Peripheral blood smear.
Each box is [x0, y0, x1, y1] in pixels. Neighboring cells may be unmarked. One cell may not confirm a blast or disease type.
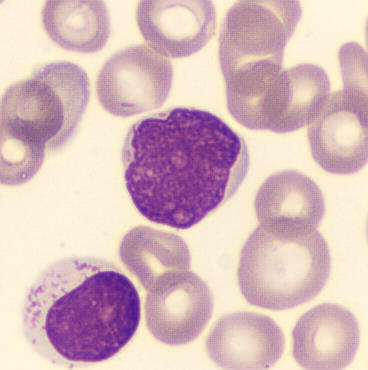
[14, 255, 140, 368]: large granular lymphocyte
[120, 103, 249, 232]: lymphoblast